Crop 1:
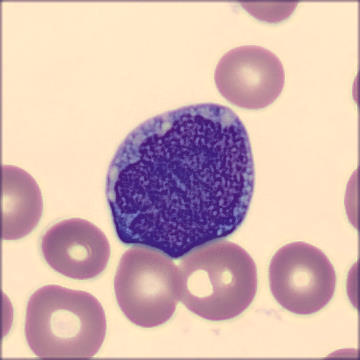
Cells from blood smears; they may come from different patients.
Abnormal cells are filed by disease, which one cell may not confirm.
Acute promyelocytic leukemia (AML-M3) cell.
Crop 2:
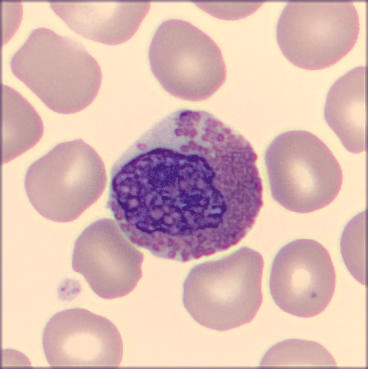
Eosinophil.
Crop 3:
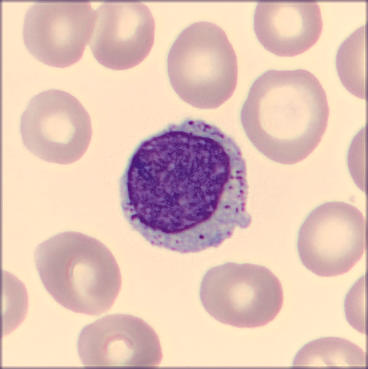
Large granular lymphocyte.